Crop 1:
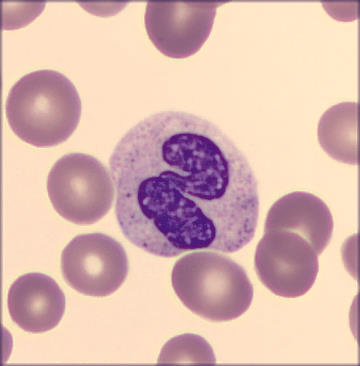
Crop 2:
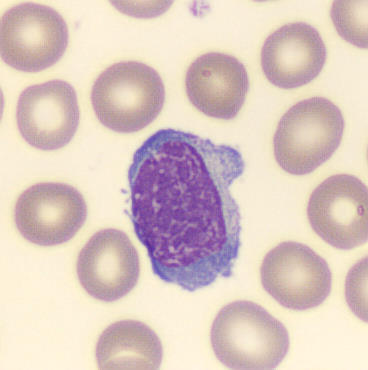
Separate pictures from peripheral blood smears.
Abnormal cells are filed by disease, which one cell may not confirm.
Crop 1: neutrophil
Crop 2: hyperbasophilic/activated lymphocyte